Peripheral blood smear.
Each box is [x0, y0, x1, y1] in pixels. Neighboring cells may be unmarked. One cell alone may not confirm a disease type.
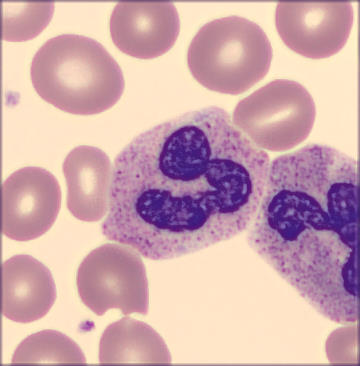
Neutrophil: [100, 106, 270, 261]